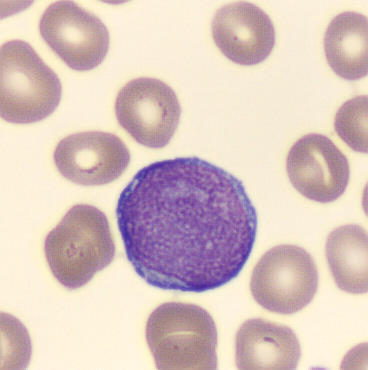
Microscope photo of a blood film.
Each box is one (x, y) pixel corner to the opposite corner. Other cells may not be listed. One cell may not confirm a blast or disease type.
Undifferentiated blast: (112, 153) to (262, 297)